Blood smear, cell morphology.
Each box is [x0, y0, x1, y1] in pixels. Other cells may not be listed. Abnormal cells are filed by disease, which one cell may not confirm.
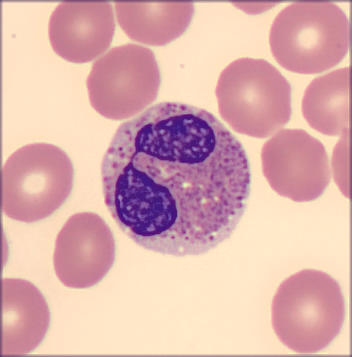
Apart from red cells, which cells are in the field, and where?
Eosinophil: [99, 101, 252, 258]